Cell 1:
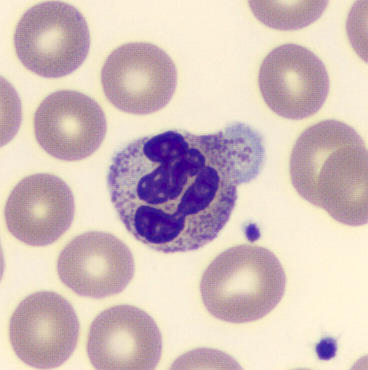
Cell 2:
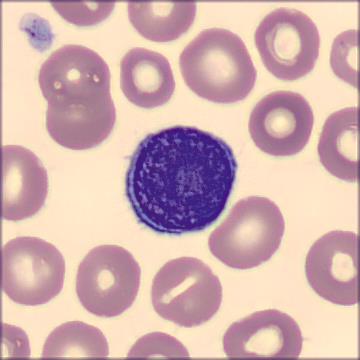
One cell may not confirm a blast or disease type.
Cells from blood smears; they may come from different patients.
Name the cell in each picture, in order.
Cell 1: neutrophil
Cell 2: mantle cell lymphoma cell